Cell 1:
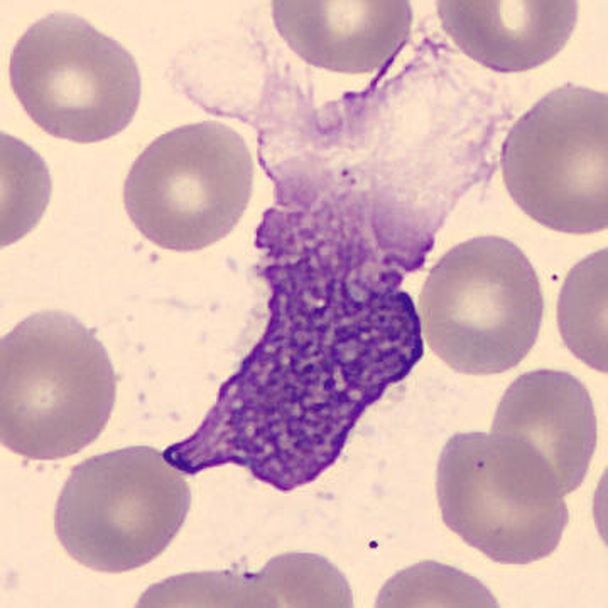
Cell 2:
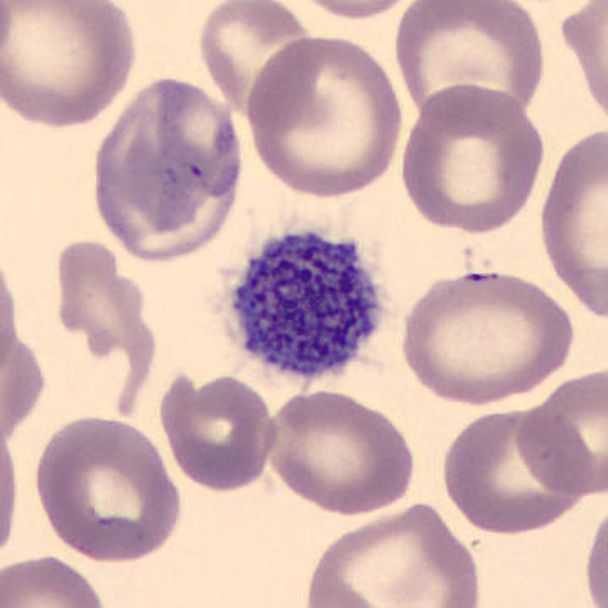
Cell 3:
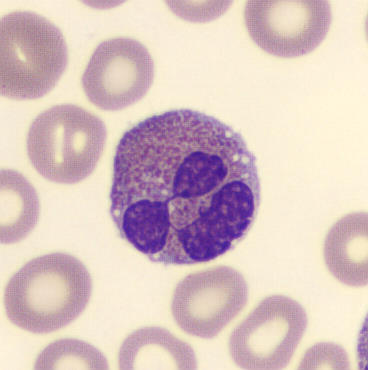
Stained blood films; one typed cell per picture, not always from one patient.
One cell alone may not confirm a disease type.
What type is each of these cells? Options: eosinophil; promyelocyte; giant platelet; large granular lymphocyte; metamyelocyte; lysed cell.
Cell 1: lysed cell
Cell 2: giant platelet
Cell 3: eosinophil